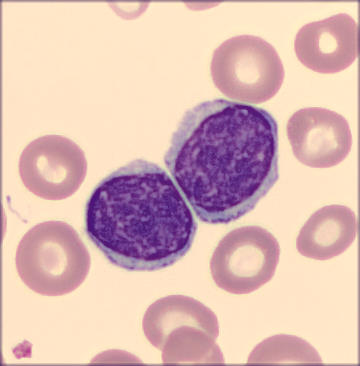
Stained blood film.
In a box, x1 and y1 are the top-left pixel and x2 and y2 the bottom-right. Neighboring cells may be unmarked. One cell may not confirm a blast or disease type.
Chronic lymphocytic leukemia cell: x1=84 y1=157 x2=195 y2=274
Chronic lymphocytic leukemia cell: x1=165 y1=96 x2=279 y2=224